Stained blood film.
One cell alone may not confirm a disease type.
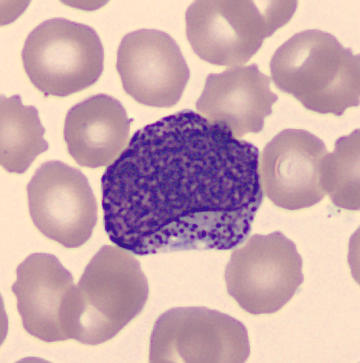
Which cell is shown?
Promyelocyte.